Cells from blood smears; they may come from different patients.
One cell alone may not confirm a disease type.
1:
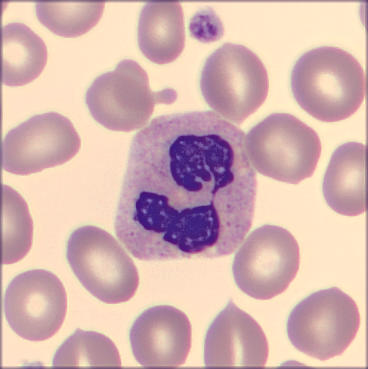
Neutrophil.
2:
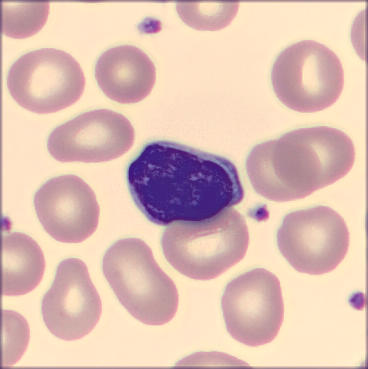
Chronic lymphocytic leukemia cell.